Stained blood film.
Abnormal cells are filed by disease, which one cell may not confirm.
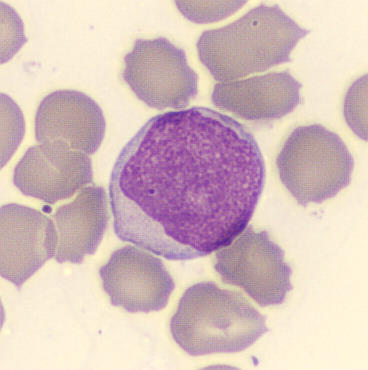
Monoblast.